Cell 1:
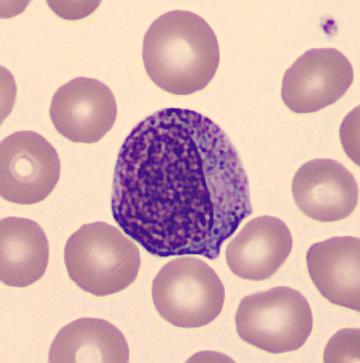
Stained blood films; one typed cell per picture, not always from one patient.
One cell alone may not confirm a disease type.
Myelocyte.
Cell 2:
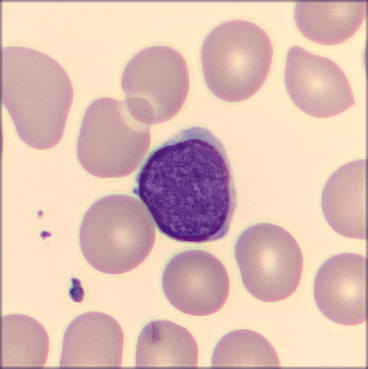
Follicular lymphoma cell.